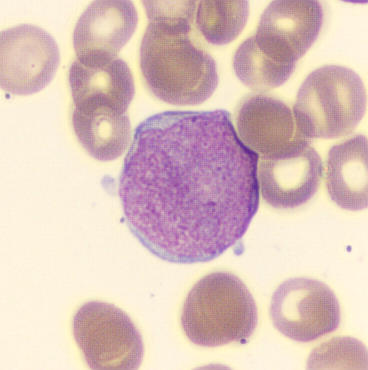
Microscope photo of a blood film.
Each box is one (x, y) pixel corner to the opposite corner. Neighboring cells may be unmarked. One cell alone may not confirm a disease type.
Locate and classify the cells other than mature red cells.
Acute promyelocytic leukemia (AML-M3) cell: (116, 106) to (261, 267)